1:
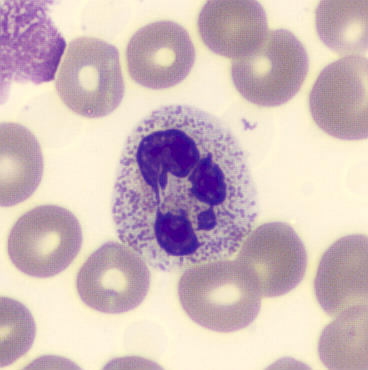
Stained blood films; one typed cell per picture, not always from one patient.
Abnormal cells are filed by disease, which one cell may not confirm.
Neutrophil.
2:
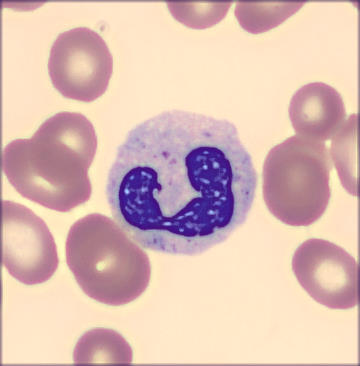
Neutrophil.
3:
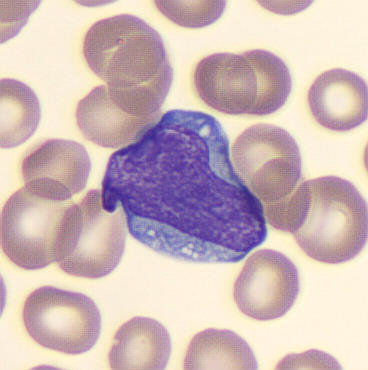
Mantle cell lymphoma cell.